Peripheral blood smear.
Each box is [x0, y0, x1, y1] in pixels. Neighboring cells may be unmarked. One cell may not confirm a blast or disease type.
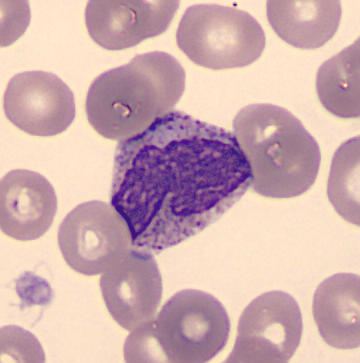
Metamyelocyte: [108, 107, 254, 252]